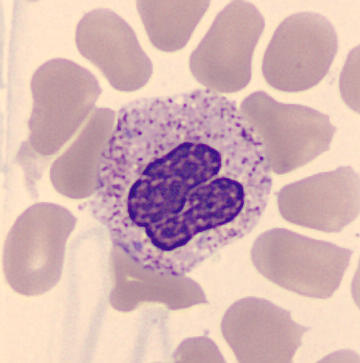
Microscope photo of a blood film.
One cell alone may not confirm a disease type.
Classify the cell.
Metamyelocyte.